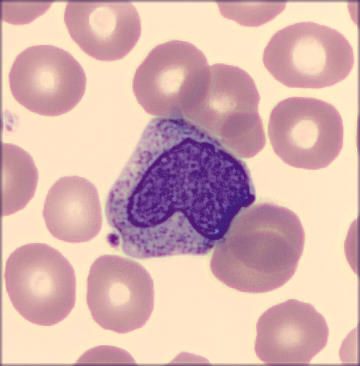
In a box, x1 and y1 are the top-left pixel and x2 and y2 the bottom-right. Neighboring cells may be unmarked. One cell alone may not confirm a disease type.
Stained blood film.
Metamyelocyte: x1=102 y1=117 x2=254 y2=259